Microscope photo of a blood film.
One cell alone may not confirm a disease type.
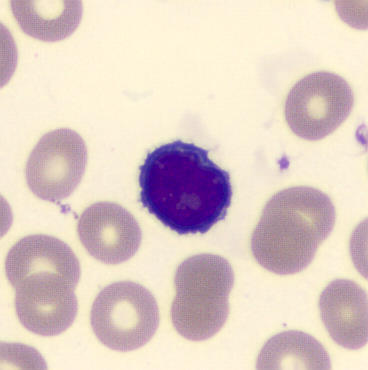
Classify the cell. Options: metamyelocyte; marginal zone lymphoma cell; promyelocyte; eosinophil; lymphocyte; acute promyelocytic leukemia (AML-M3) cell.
Lymphocyte.